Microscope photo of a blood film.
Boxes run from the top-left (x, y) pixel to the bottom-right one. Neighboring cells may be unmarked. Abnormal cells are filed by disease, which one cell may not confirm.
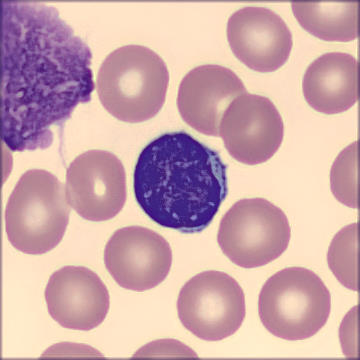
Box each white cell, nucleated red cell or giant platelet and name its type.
Lysed cell: (0, 9) to (105, 146)
Chronic lymphocytic leukemia cell: (131, 129) to (229, 233)